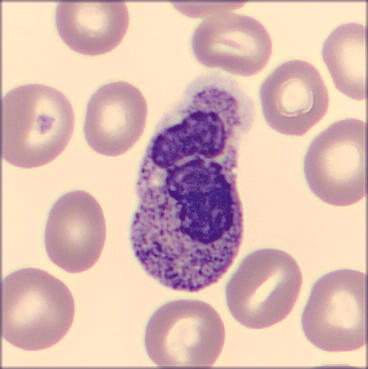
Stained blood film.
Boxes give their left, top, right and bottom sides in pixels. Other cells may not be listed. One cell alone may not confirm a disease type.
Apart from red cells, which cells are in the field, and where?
Neutrophil: left=128, top=73, right=253, bottom=297